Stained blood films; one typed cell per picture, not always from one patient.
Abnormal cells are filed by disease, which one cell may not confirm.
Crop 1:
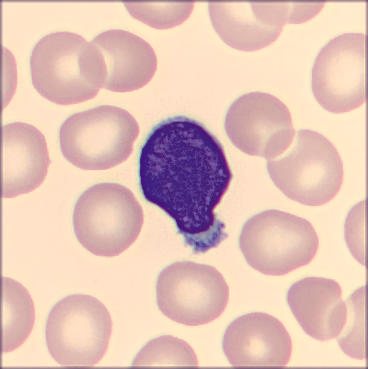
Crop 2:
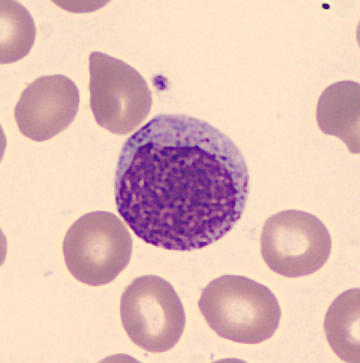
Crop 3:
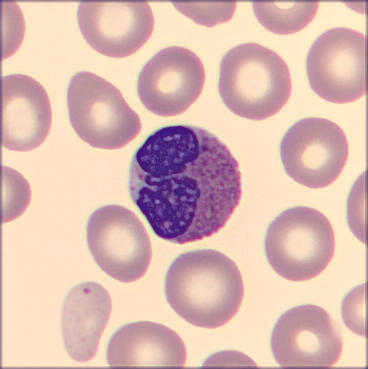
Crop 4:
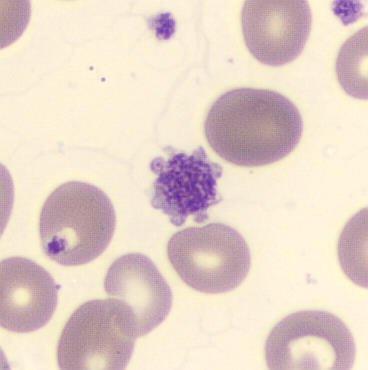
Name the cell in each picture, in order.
Crop 1: Sézary cell
Crop 2: myelocyte
Crop 3: eosinophil
Crop 4: giant platelet